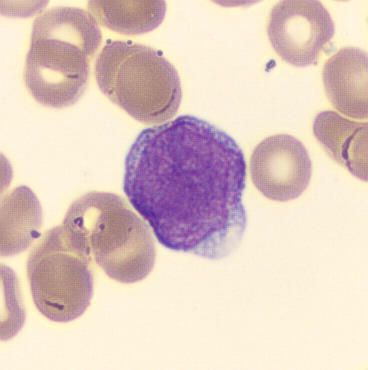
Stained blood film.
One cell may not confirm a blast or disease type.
Acute promyelocytic leukemia (AML-M3) cell.